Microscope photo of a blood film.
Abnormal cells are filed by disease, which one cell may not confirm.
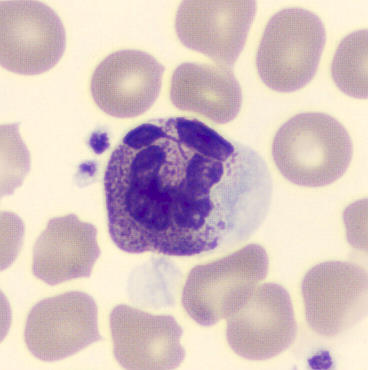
Neutrophil.